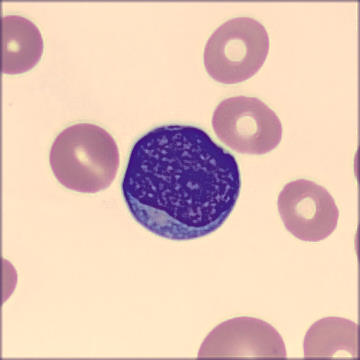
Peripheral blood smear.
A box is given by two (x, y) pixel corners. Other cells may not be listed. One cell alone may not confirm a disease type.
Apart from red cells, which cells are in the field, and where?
Lymphoblast: (120, 121)-(243, 242)